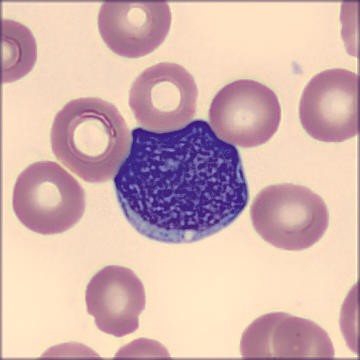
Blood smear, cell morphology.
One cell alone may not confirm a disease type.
Classified as an undifferentiated blast.